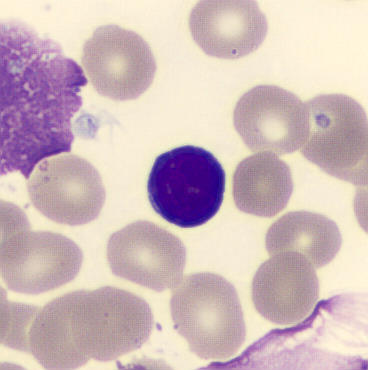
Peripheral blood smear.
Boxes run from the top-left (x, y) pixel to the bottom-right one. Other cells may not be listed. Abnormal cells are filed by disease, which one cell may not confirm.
Lysed cell: (0, 34) to (86, 169)
Chronic lymphocytic leukemia cell: (143, 141) to (228, 228)